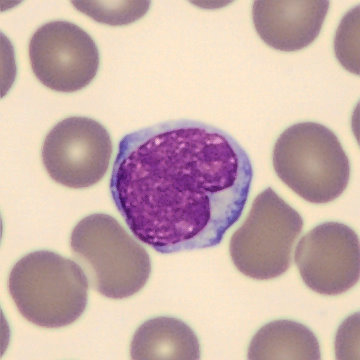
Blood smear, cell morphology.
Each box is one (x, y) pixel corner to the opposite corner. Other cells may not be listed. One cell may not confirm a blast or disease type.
(108, 115) to (255, 256): follicular lymphoma cell